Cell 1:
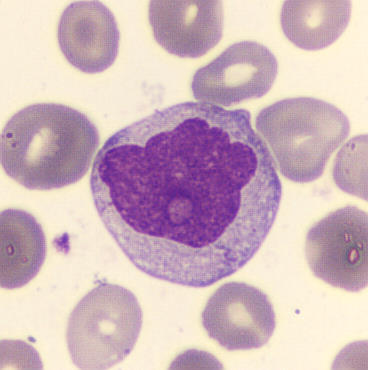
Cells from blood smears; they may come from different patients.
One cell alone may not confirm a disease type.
Monoblast.
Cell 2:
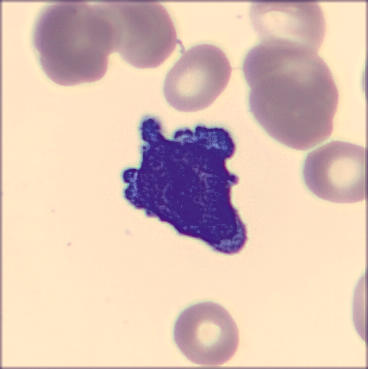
Acute promyelocytic leukemia (AML-M3) cell.